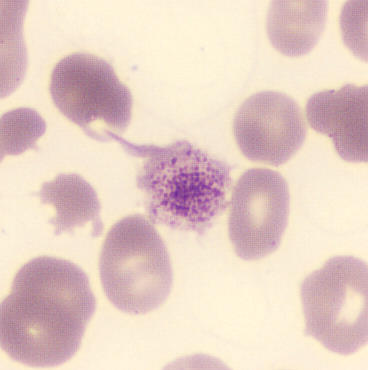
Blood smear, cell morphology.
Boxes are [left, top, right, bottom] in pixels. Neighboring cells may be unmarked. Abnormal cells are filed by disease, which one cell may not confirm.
Giant platelet: [135, 138, 232, 236]